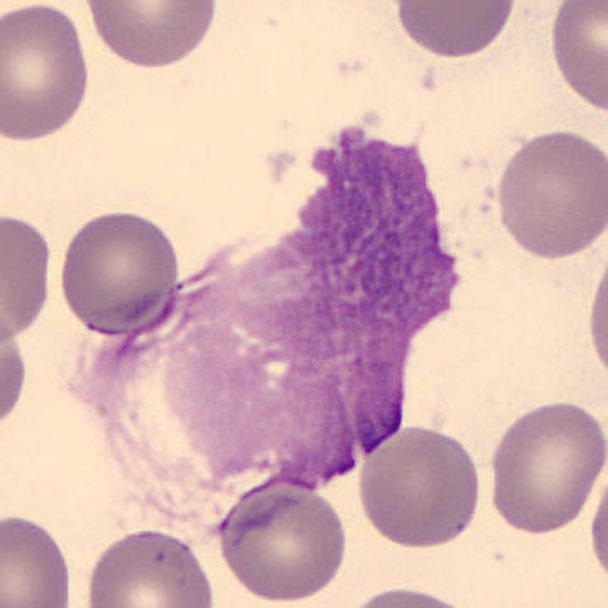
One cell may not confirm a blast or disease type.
Microscope photo of a blood film.
Classified as a lysed cell.